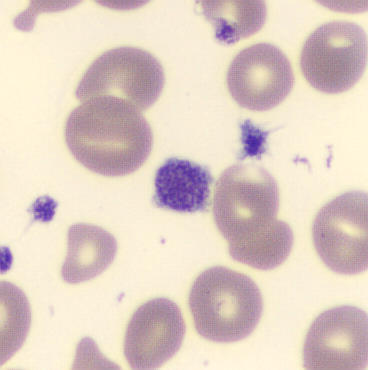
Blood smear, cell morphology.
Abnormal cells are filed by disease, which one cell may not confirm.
Classified as a giant platelet.